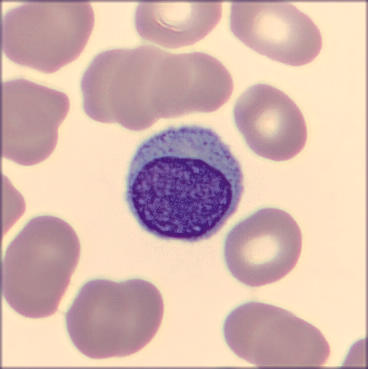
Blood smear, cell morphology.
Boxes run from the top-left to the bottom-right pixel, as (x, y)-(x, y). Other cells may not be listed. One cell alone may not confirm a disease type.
Large granular lymphocyte: (123, 123)-(245, 242)